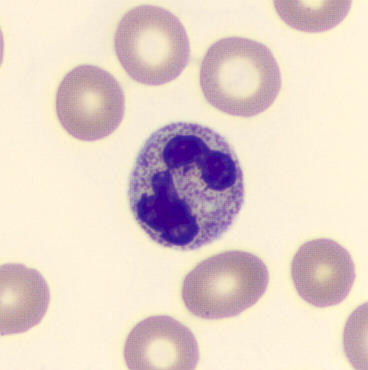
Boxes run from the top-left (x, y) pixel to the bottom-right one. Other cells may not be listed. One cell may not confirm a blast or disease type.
Stained blood film.
Neutrophil: (126, 117) to (247, 253)